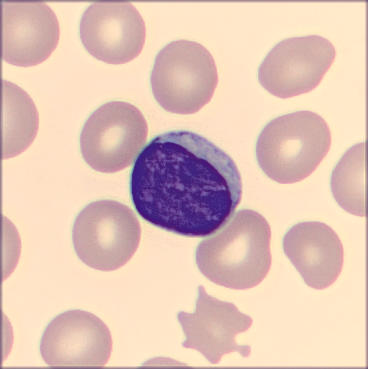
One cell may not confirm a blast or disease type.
Microscope photo of a blood film.
Cell type: chronic lymphocytic leukemia cell.